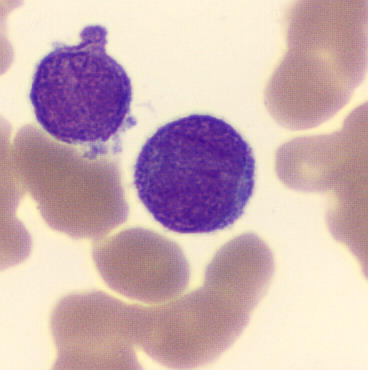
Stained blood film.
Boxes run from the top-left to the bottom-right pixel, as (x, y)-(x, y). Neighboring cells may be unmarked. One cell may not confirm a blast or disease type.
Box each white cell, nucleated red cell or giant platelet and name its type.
Acute promyelocytic leukemia (AML-M3) cell: (28, 25)-(133, 145)
Acute promyelocytic leukemia (AML-M3) cell: (132, 108)-(259, 237)